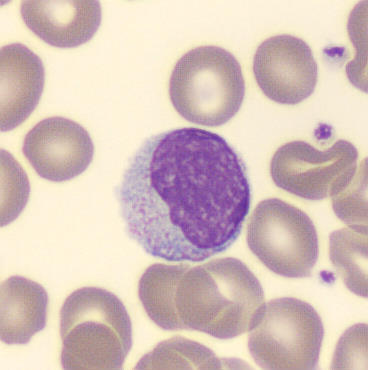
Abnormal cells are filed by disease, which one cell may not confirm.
Blood smear, cell morphology.
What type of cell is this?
This is a large granular lymphocyte.